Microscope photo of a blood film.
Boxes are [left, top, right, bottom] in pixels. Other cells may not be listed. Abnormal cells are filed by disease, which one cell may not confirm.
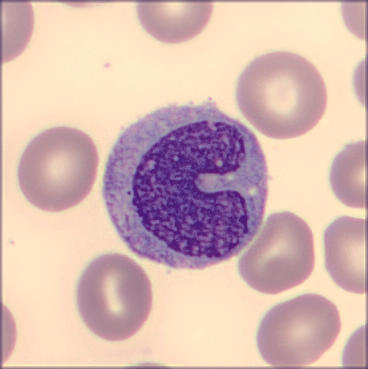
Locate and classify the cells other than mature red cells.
Monocyte: [100, 100, 271, 272]